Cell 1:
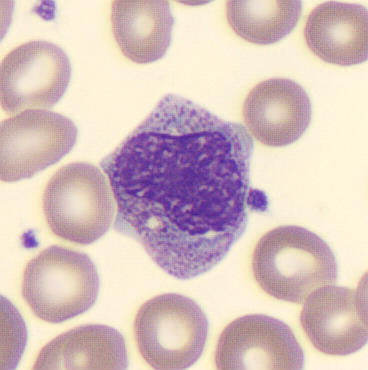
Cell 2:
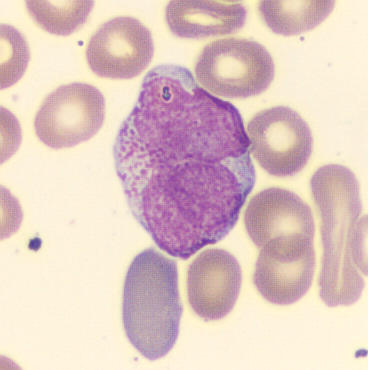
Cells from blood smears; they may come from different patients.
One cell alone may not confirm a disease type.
Cell 1: metamyelocyte
Cell 2: acute promyelocytic leukemia (AML-M3) cell